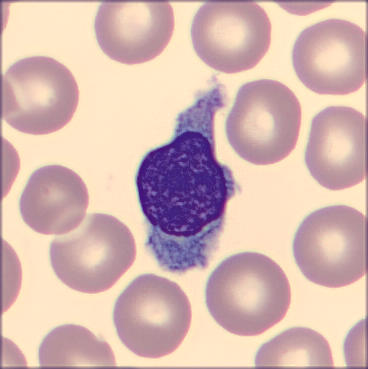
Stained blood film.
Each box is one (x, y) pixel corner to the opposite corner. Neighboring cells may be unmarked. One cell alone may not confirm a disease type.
(132, 83) to (236, 274): lymphocyte